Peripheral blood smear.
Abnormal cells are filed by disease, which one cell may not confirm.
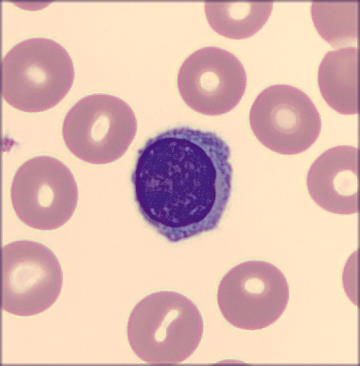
Lymphocyte.